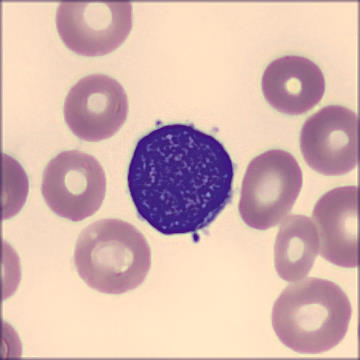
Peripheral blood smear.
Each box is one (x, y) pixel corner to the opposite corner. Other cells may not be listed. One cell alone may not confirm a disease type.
Undifferentiated blast: (126, 121) to (235, 235)